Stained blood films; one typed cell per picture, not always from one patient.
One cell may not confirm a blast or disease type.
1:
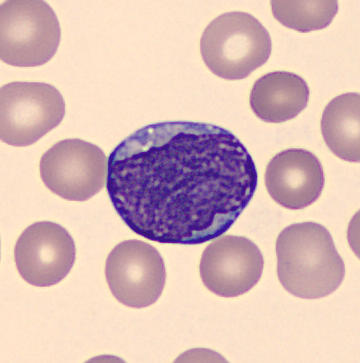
Lymphoblast.
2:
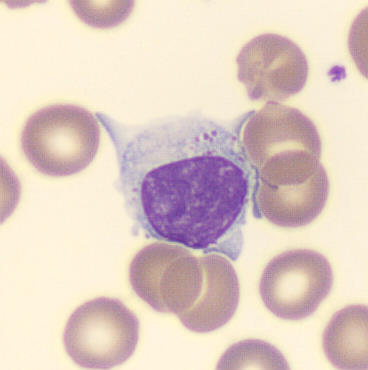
Large granular lymphocyte.